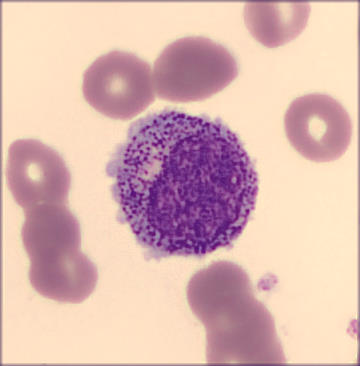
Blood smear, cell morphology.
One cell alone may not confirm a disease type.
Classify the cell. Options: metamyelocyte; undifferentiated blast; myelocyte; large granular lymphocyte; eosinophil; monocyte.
Myelocyte.